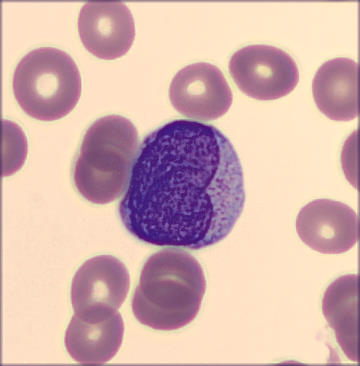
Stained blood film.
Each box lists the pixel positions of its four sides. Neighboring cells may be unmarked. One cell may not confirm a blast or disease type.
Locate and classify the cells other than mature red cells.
Myeloblast: left=118, top=117, right=249, bottom=253